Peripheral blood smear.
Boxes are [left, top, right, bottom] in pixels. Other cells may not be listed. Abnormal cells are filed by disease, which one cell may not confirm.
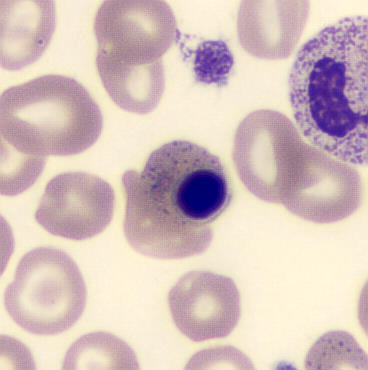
Erythroblast: [121, 135, 231, 259]